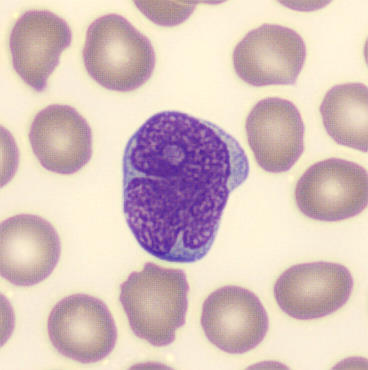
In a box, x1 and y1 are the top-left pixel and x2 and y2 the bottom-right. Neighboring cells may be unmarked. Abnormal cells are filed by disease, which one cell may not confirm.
Microscope photo of a blood film.
Lymphoblast: x1=116 y1=108 x2=250 y2=267